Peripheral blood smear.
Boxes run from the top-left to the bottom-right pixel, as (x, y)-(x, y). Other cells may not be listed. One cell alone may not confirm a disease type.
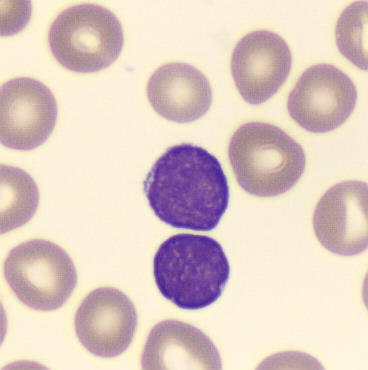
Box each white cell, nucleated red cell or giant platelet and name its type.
Follicular lymphoma cell: (141, 140)-(232, 231)
Follicular lymphoma cell: (151, 230)-(229, 310)